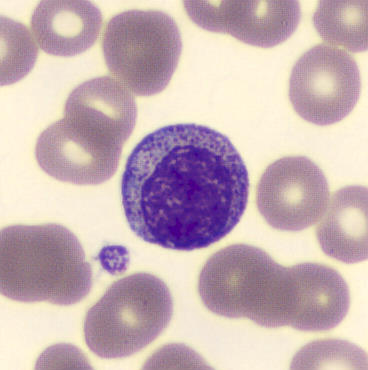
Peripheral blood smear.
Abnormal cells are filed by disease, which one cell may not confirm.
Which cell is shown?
The cell is a myelocyte.